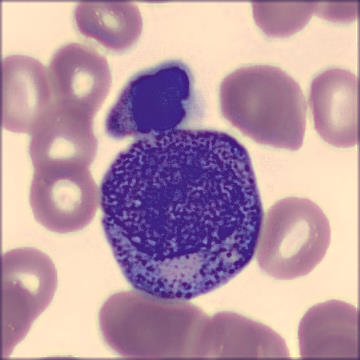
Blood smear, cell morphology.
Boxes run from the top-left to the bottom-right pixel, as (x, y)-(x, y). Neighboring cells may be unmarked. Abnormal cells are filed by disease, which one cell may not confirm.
Promyelocyte: (96, 126)-(266, 301)